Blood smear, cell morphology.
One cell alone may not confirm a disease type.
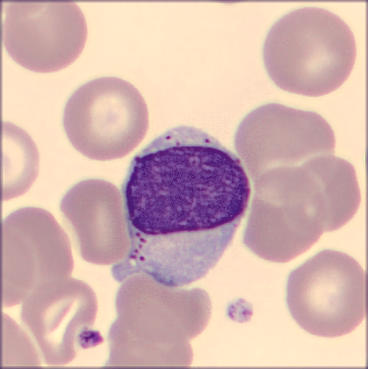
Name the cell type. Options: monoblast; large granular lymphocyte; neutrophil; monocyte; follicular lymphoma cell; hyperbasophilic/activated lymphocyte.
This is a large granular lymphocyte.